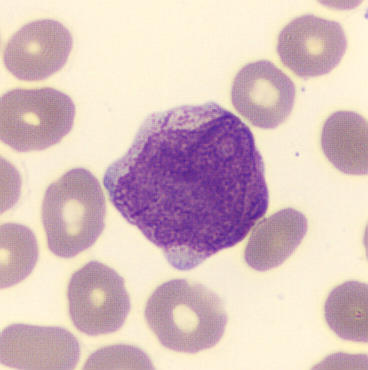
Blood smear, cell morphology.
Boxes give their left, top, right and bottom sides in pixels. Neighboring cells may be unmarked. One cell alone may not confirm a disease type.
Acute promyelocytic leukemia (AML-M3) cell: left=102, top=101, right=270, bottom=270